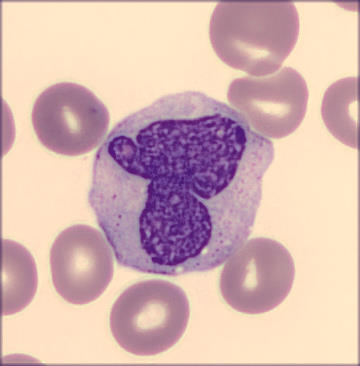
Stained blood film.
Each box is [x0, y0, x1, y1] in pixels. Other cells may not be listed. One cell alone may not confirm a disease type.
[87, 89, 267, 279]: monocyte